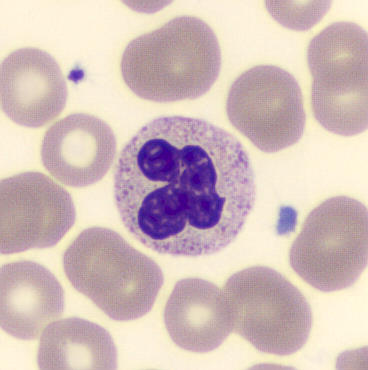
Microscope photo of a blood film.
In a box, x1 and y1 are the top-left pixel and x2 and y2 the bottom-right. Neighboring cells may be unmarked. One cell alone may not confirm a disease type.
x1=112 y1=113 x2=258 y2=261: neutrophil